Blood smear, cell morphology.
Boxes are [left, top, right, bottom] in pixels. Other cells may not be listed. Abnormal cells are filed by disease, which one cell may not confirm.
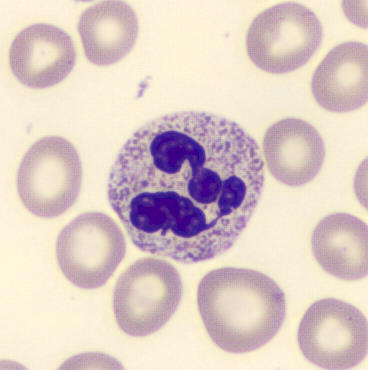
[105, 107, 267, 265]: neutrophil